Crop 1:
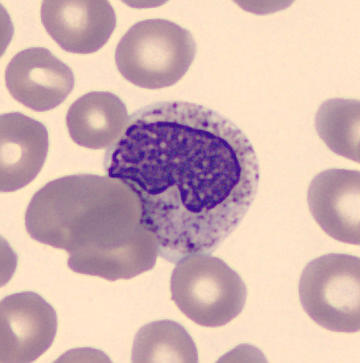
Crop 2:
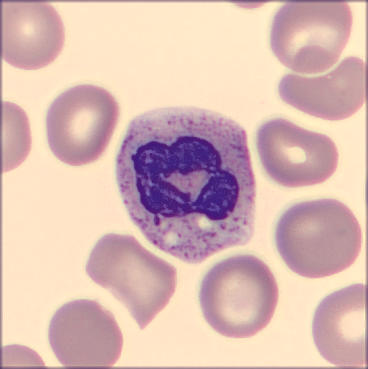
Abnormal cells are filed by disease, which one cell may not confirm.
Stained blood films; one typed cell per picture, not always from one patient.
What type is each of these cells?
Crop 1: metamyelocyte
Crop 2: neutrophil